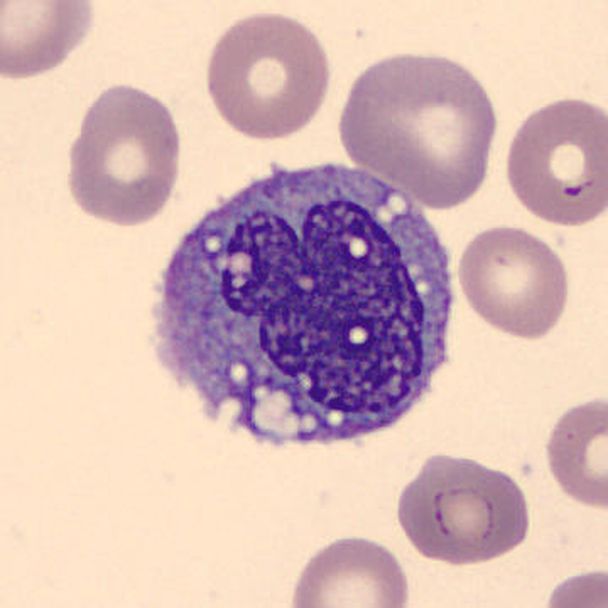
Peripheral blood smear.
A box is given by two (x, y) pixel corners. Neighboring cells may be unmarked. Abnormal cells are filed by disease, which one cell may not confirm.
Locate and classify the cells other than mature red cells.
Monoblast: (148, 158)-(460, 452)